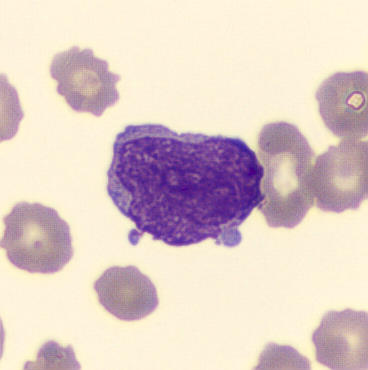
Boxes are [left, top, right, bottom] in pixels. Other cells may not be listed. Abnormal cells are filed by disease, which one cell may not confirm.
Microscope photo of a blood film.
Acute promyelocytic leukemia (AML-M3) cell: [105, 119, 264, 248]